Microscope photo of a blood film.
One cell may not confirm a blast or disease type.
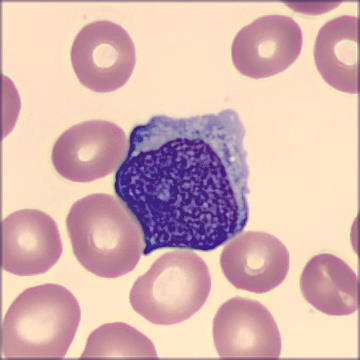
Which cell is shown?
The cell is an undifferentiated blast.